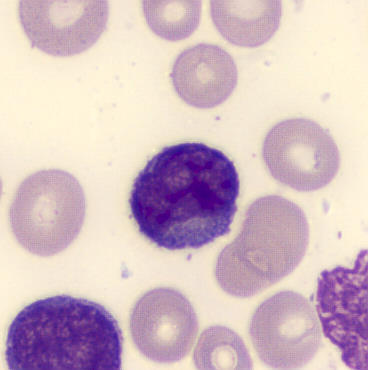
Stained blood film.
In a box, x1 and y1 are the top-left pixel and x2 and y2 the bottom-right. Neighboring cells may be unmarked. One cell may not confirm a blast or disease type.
Lymphoblast: x1=2 y1=289 x2=126 y2=369
Lymphoblast: x1=127 y1=137 x2=242 y2=251